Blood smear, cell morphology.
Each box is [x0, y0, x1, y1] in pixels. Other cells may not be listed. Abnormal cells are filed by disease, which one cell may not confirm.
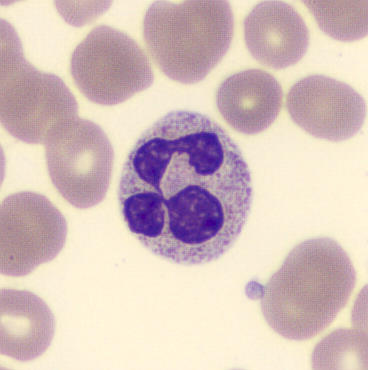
Neutrophil: [116, 108, 256, 267]